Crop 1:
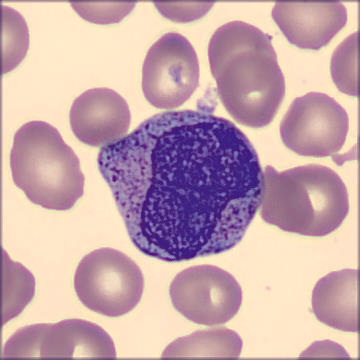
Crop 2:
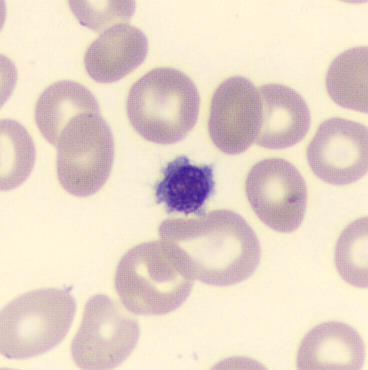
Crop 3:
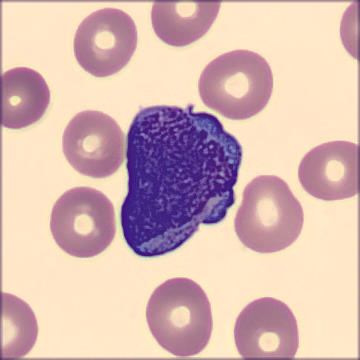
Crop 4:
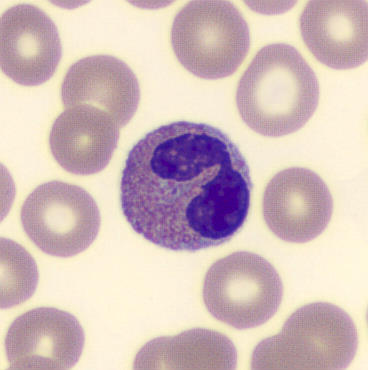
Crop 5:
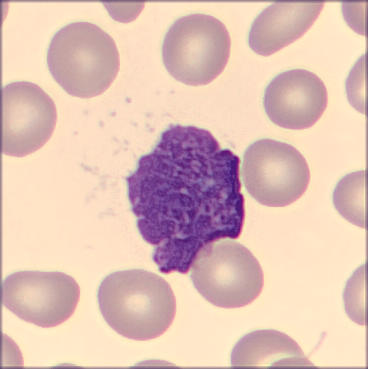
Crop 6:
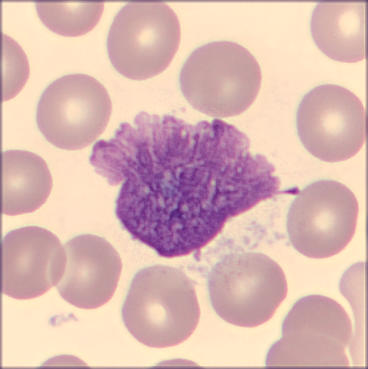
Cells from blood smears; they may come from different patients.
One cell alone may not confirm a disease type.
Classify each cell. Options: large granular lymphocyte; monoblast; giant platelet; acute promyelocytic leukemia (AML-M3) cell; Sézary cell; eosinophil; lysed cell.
Crop 1: acute promyelocytic leukemia (AML-M3) cell
Crop 2: giant platelet
Crop 3: acute promyelocytic leukemia (AML-M3) cell
Crop 4: eosinophil
Crop 5: lysed cell
Crop 6: lysed cell